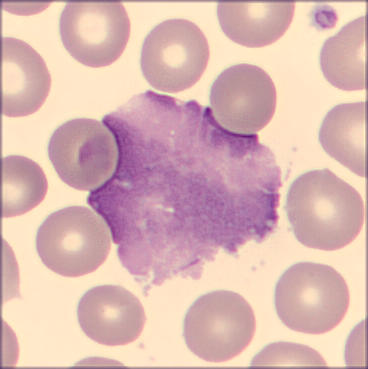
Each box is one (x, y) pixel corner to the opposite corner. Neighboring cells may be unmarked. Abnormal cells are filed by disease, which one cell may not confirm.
Blood smear, cell morphology.
Lysed cell: (86, 89) to (278, 293)